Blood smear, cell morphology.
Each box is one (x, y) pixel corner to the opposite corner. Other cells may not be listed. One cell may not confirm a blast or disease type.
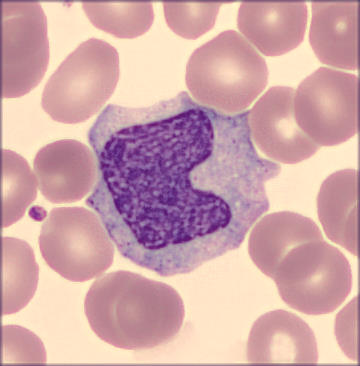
Monocyte: (86, 88) to (271, 277)